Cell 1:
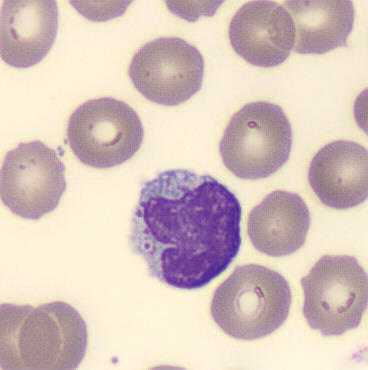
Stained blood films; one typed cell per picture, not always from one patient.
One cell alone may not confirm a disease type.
Large granular lymphocyte.
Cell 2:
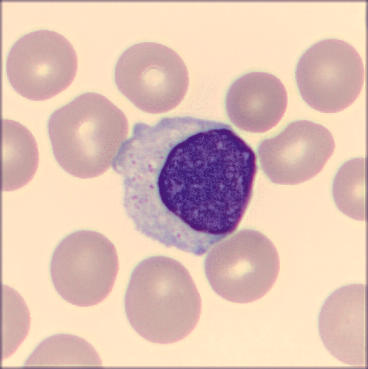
Large granular lymphocyte.